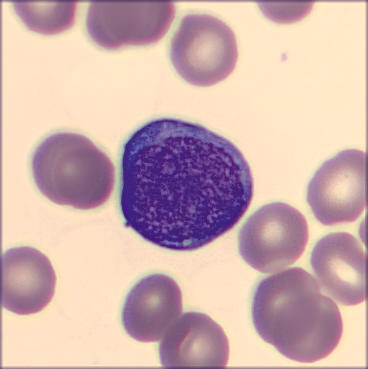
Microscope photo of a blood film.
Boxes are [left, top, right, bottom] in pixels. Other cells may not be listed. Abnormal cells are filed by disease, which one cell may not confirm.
[117, 115, 254, 253]: lymphoblast